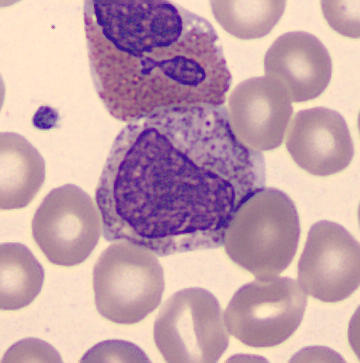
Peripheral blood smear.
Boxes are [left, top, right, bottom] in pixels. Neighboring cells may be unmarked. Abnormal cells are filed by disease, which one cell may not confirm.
Myelocyte: [94, 101, 263, 256]